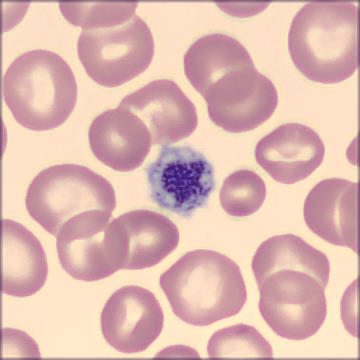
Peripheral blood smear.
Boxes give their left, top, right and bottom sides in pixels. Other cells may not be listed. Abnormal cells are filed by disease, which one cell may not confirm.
Giant platelet: left=146, top=145, right=219, bottom=216